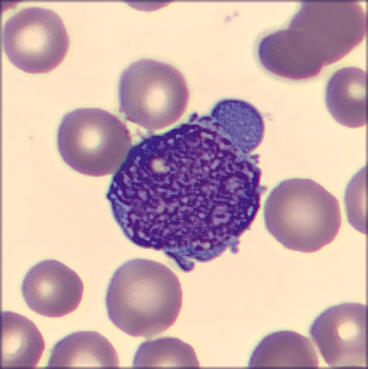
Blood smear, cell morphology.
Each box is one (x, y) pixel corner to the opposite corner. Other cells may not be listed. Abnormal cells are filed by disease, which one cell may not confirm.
Lymphoblast: (105, 102) to (266, 273)